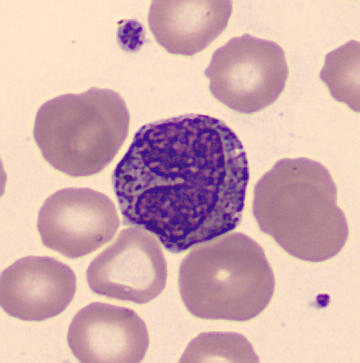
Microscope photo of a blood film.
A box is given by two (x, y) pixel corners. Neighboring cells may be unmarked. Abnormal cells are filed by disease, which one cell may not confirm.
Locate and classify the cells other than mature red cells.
Metamyelocyte: (110, 112)-(250, 255)